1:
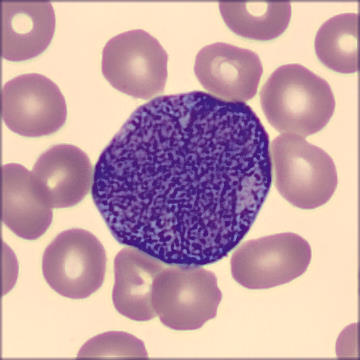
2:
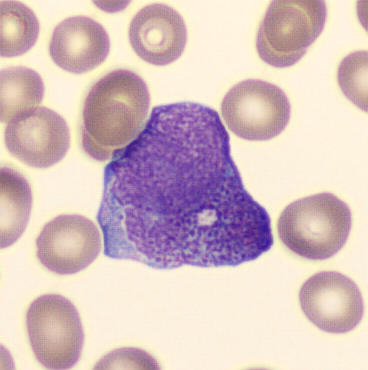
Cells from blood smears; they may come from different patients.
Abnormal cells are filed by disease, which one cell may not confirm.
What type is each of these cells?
1: acute promyelocytic leukemia (AML-M3) cell
2: acute promyelocytic leukemia (AML-M3) cell